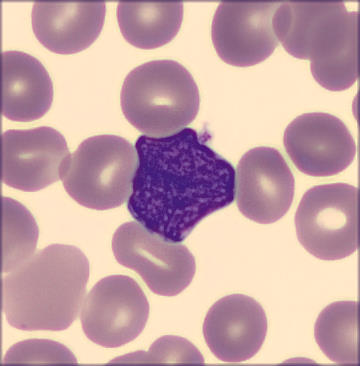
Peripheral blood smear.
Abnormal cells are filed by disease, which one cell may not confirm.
The cell is a follicular lymphoma cell.